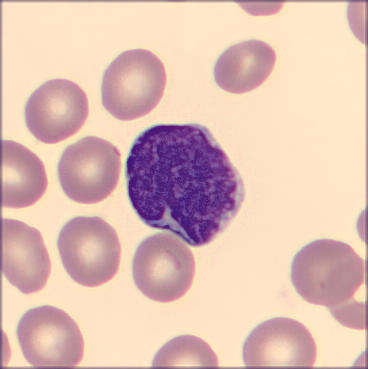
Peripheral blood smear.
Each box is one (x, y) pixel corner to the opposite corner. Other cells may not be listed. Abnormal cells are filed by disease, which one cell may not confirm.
Lymphoblast: (124, 120) to (244, 247)